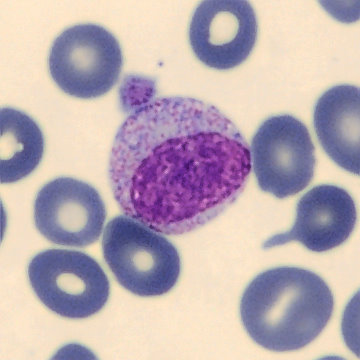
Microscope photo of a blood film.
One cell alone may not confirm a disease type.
Myelocyte.